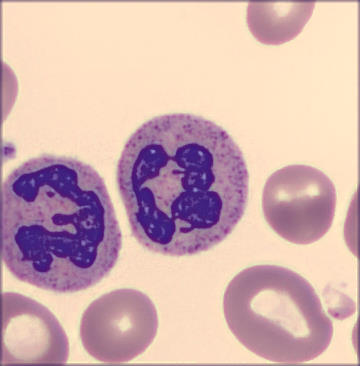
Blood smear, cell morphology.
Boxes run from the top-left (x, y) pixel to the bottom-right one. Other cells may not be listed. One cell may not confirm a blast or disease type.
Neutrophil: (1, 152) to (120, 295)
Neutrophil: (116, 111) to (250, 259)